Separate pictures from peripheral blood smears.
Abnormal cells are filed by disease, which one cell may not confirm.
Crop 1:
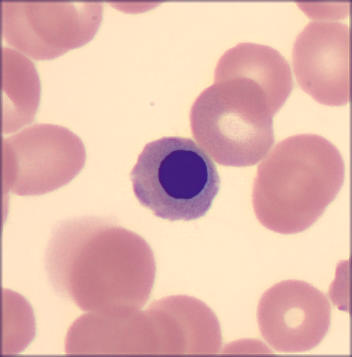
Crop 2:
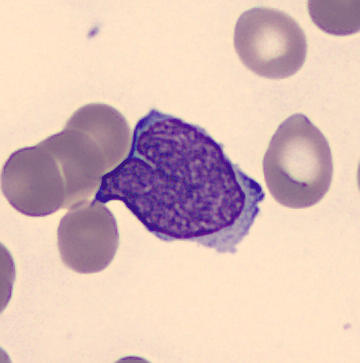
Crop 1: erythroblast
Crop 2: lymphoblast